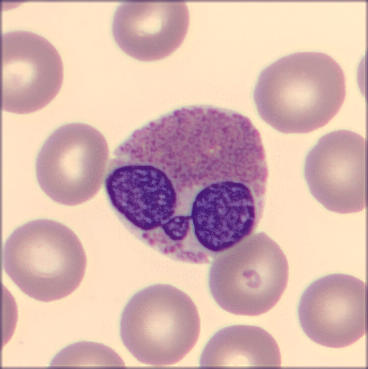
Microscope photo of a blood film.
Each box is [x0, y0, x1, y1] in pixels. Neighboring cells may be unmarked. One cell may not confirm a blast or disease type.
Eosinophil: [104, 105, 269, 266]